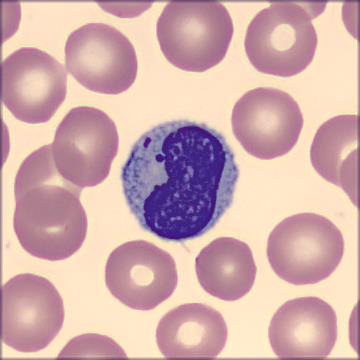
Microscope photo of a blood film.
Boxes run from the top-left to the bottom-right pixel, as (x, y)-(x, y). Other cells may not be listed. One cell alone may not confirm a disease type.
Large granular lymphocyte: (120, 117)-(241, 241)